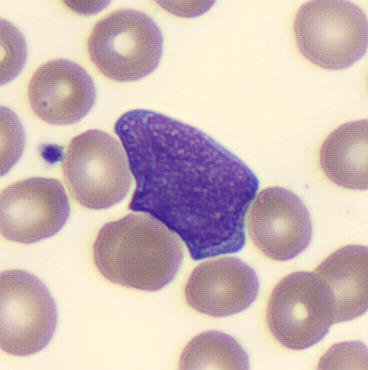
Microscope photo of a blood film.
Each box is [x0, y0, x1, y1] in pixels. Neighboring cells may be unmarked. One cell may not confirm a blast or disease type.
Undifferentiated blast: [114, 103, 261, 260]